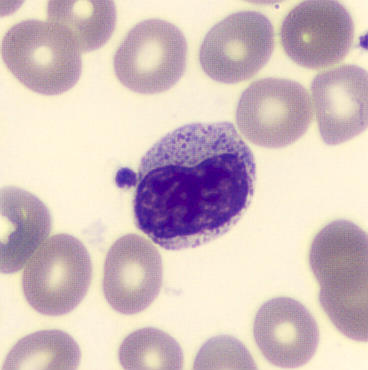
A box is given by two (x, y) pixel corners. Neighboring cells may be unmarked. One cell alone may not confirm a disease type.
Stained blood film.
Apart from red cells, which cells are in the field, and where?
Metamyelocyte: (130, 118)-(260, 252)